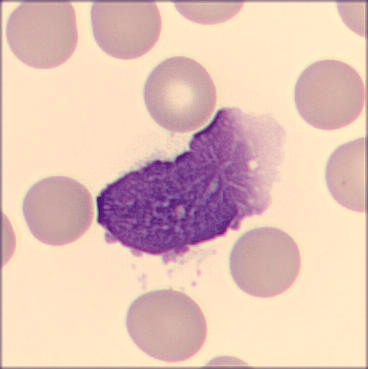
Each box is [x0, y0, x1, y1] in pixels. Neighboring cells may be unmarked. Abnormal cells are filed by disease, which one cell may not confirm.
Microscope photo of a blood film.
Lysed cell: [95, 109, 279, 264]